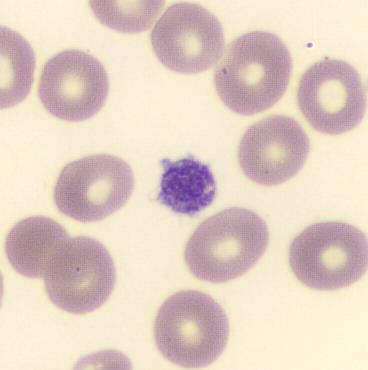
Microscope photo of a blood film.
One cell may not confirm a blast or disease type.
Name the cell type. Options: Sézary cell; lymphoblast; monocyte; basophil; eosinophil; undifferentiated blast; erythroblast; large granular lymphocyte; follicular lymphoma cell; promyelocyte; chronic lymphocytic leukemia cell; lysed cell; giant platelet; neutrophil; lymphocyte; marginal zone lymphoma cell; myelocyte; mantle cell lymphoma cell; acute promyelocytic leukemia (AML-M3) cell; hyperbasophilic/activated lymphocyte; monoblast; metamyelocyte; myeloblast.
This is a giant platelet.